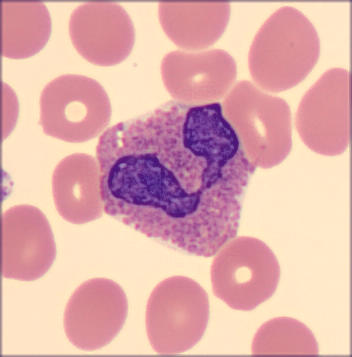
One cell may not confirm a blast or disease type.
Stained blood film.
Classified as an eosinophil.